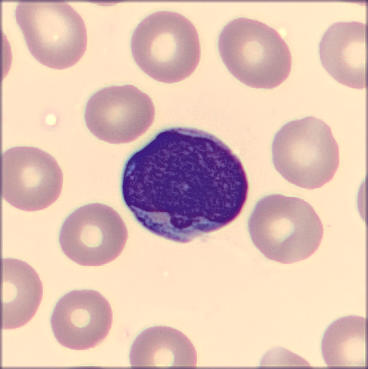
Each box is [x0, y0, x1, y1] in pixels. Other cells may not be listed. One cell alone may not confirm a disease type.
Blood smear, cell morphology.
[120, 124, 248, 244]: lymphoblast